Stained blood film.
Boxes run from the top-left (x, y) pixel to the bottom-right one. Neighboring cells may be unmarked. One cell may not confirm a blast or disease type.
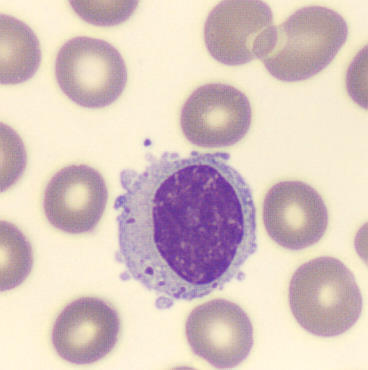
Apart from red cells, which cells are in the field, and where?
Large granular lymphocyte: (113, 148) to (259, 305)